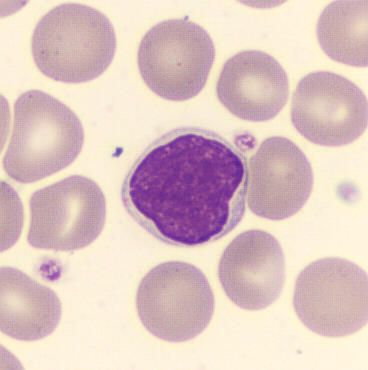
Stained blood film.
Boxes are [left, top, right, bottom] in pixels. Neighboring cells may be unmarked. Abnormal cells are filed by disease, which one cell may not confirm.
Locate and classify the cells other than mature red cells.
Lymphocyte: [122, 124, 249, 249]